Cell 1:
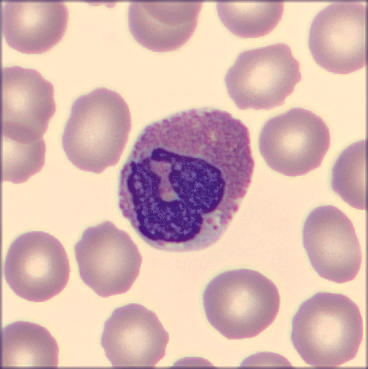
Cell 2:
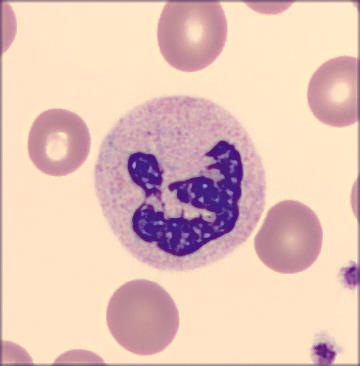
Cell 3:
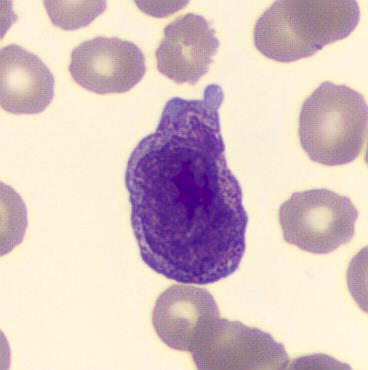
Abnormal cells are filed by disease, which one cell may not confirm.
Cells from blood smears; they may come from different patients.
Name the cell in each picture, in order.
Cell 1: eosinophil
Cell 2: neutrophil
Cell 3: acute promyelocytic leukemia (AML-M3) cell